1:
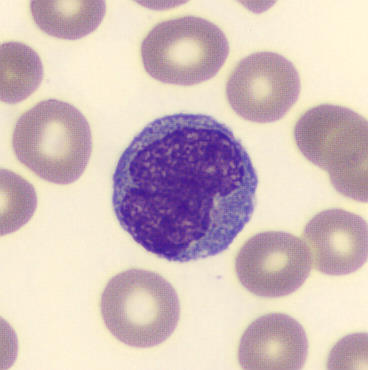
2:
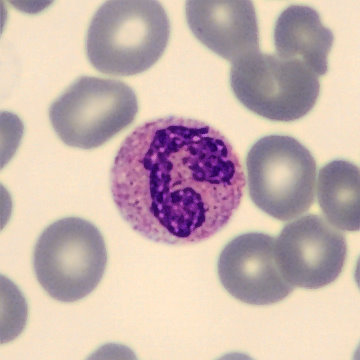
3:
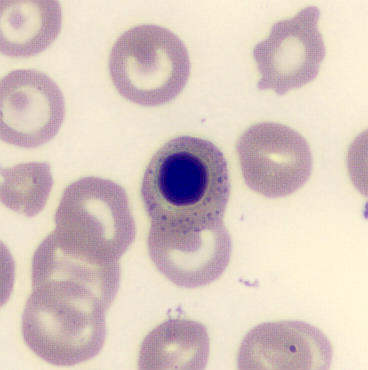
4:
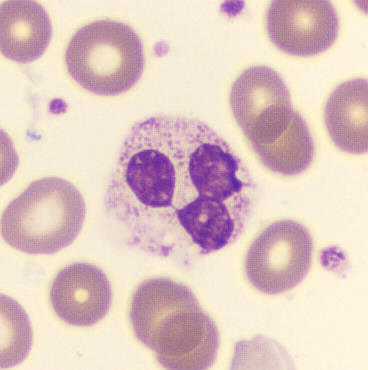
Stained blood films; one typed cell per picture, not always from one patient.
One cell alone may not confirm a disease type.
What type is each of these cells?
1: monocyte
2: neutrophil
3: erythroblast
4: neutrophil